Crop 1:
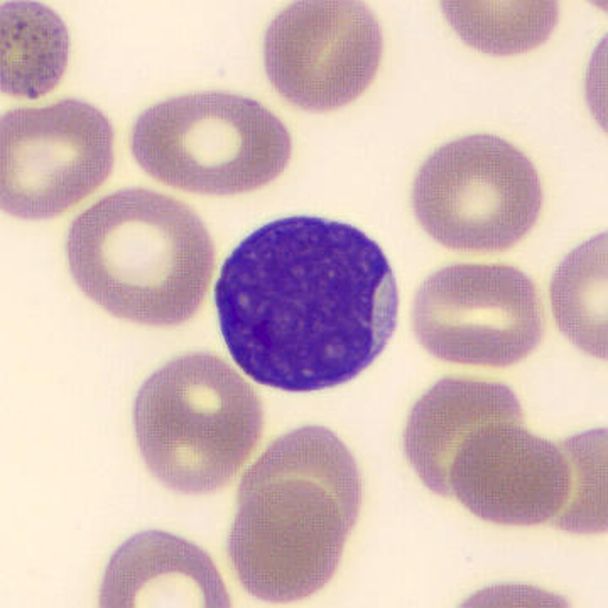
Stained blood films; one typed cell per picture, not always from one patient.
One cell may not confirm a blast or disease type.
Undifferentiated blast.
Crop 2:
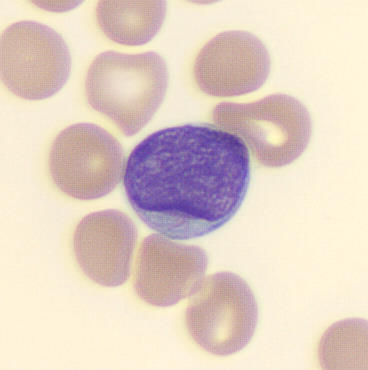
Myeloblast.